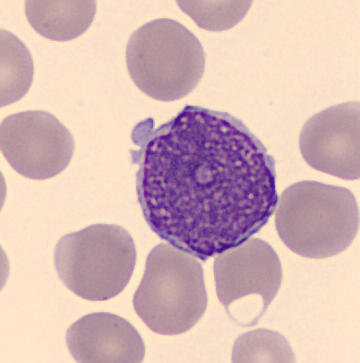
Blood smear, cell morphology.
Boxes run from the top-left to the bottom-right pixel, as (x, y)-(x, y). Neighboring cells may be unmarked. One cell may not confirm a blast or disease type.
(133, 103)-(277, 260): mantle cell lymphoma cell